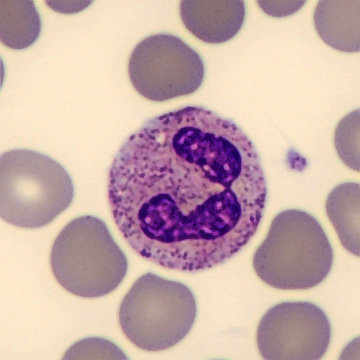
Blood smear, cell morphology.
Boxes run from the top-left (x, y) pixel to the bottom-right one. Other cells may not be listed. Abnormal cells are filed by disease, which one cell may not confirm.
Neutrophil: (103, 103) to (271, 274)